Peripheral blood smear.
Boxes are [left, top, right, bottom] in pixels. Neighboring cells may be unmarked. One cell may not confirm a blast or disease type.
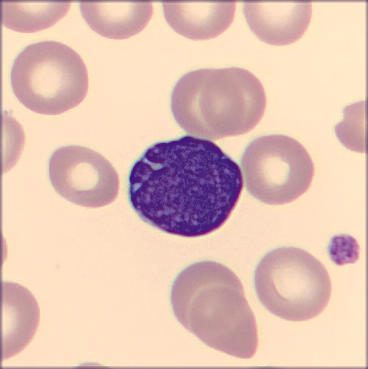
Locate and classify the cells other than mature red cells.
Lymphoblast: [126, 134, 242, 238]